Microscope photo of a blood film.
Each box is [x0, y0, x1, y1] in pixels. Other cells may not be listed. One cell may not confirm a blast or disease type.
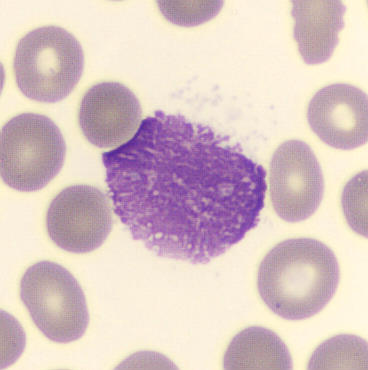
Lysed cell: [100, 109, 268, 267]